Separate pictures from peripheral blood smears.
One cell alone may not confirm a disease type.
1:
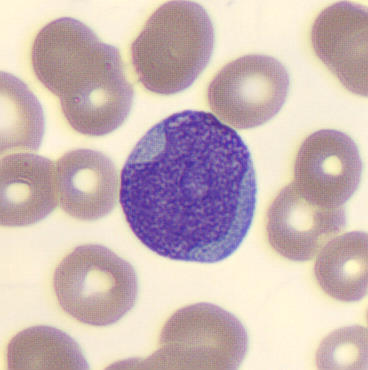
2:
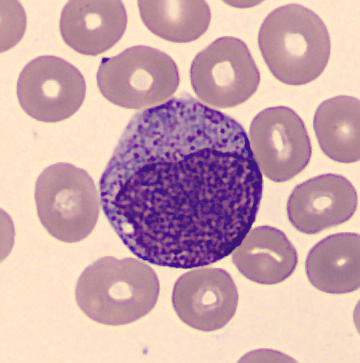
1: myeloblast
2: promyelocyte